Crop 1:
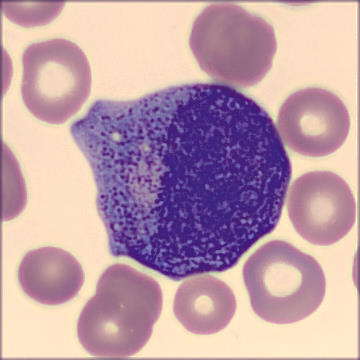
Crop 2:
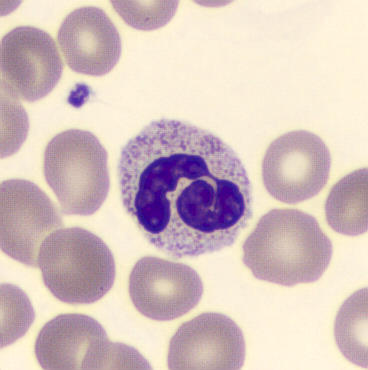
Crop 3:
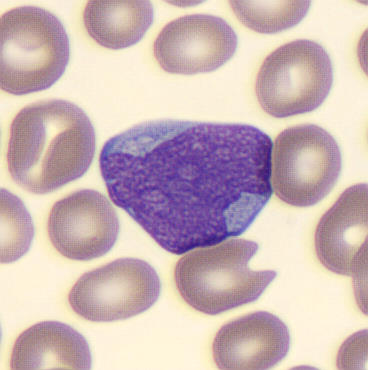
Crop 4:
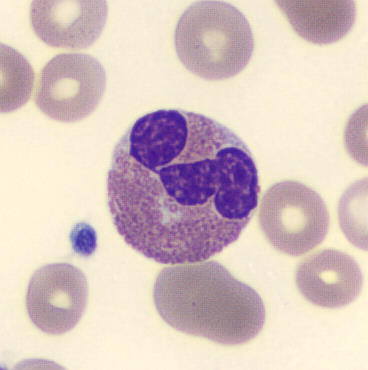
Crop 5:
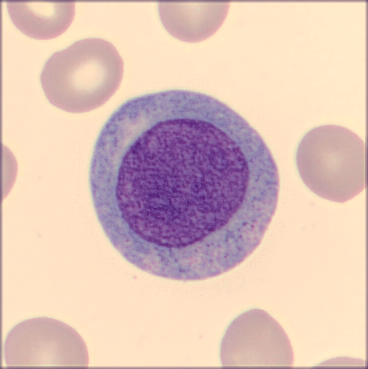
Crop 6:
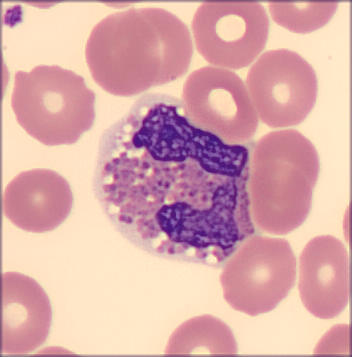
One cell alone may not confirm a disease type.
Separate pictures from peripheral blood smears.
Crop 1: promyelocyte
Crop 2: neutrophil
Crop 3: myeloblast
Crop 4: eosinophil
Crop 5: monoblast
Crop 6: eosinophil